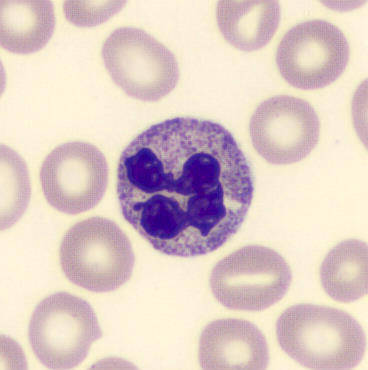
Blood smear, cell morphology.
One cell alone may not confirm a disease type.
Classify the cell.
This is a neutrophil.